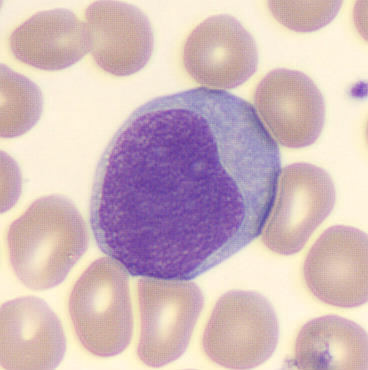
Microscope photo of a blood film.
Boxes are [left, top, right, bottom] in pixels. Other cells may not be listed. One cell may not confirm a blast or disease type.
Hyperbasophilic/activated lymphocyte: [88, 85, 283, 280]